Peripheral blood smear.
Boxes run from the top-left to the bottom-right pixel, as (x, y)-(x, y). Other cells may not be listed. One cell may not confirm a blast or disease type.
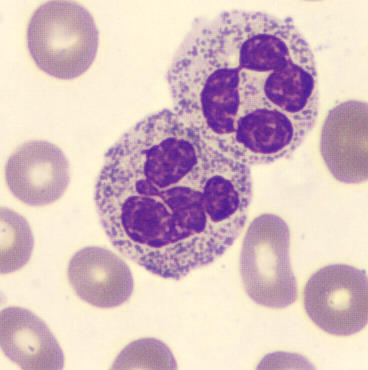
(90, 106)-(255, 281): neutrophil
(167, 8)-(322, 168): neutrophil